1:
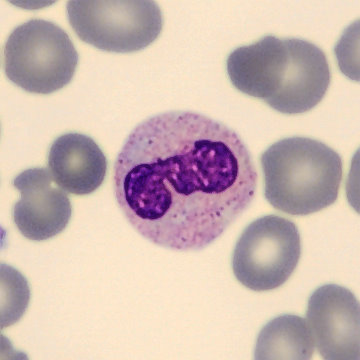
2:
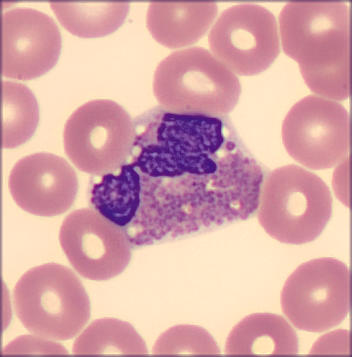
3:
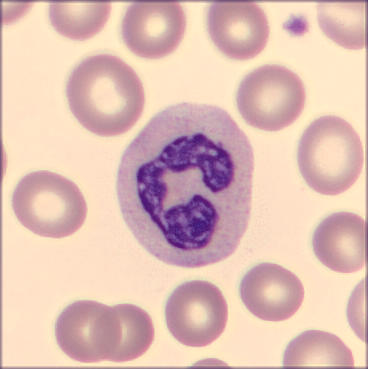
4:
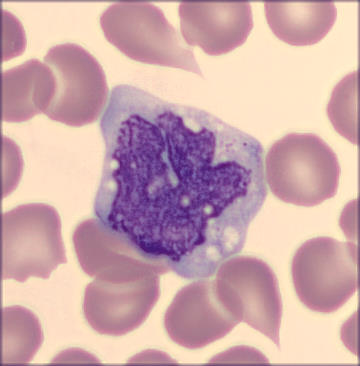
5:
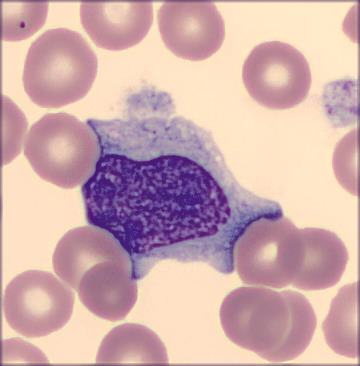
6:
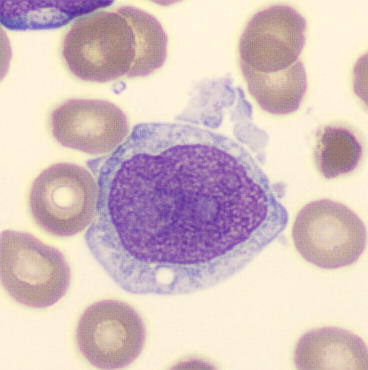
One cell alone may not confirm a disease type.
Separate pictures from peripheral blood smears.
1: neutrophil
2: eosinophil
3: neutrophil
4: monocyte
5: hyperbasophilic/activated lymphocyte
6: monoblast